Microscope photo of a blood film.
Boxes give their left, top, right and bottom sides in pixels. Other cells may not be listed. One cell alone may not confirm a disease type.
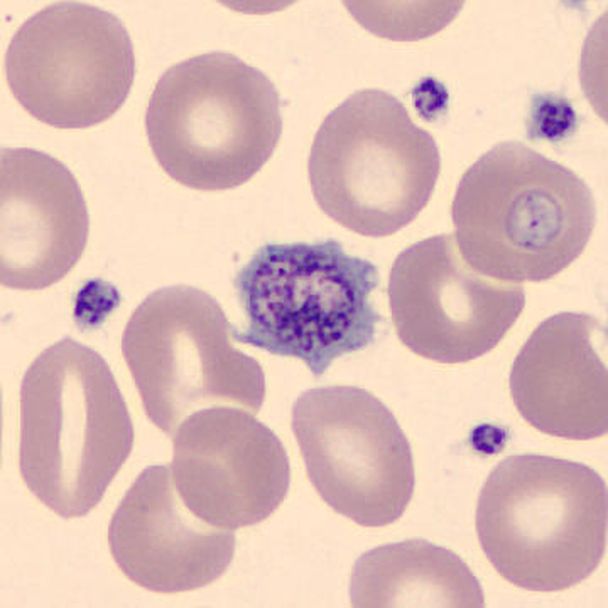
Giant platelet: left=235, top=236, right=380, bottom=372